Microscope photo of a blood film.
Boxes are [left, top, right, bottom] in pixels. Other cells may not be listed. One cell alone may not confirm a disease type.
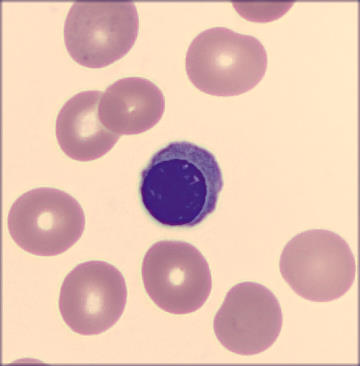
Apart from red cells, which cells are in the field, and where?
Erythroblast: [136, 140, 224, 227]